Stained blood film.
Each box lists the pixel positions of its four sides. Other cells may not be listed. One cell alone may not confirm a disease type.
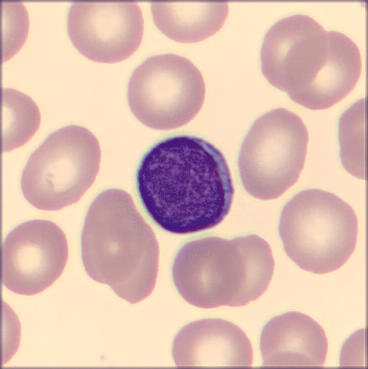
Lymphocyte: left=135, top=133, right=233, bottom=234